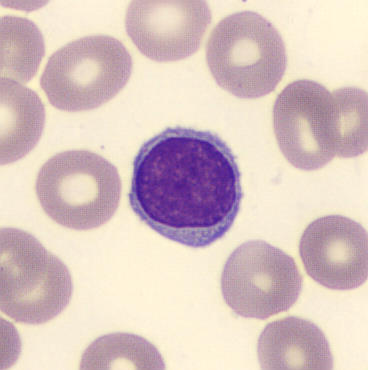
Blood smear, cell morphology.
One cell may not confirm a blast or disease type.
Lymphocyte.